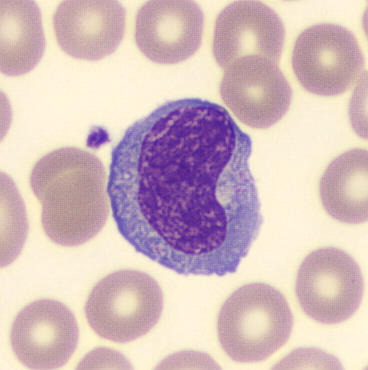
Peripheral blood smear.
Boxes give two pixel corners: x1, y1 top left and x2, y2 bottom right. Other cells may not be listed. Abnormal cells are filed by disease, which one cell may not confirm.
Hyperbasophilic/activated lymphocyte: x1=105 y1=97 x2=263 y2=278